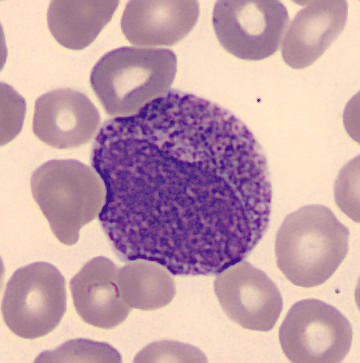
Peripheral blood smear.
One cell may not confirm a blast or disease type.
Promyelocyte.